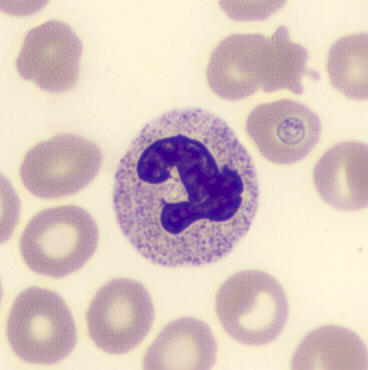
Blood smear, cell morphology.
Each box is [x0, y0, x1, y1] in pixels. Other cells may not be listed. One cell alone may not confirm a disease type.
Neutrophil: [110, 106, 261, 270]